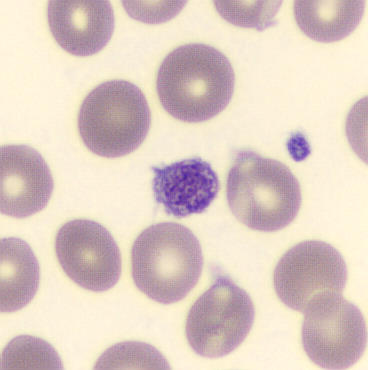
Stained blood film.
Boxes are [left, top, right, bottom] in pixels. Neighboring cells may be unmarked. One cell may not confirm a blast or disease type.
Giant platelet: [130, 152, 229, 219]